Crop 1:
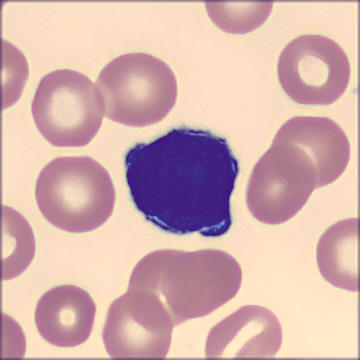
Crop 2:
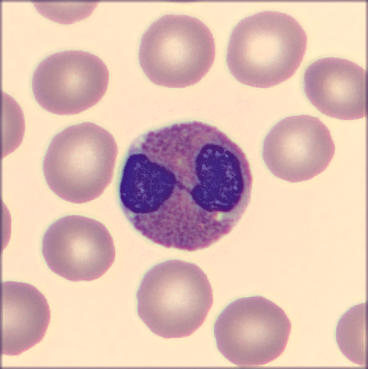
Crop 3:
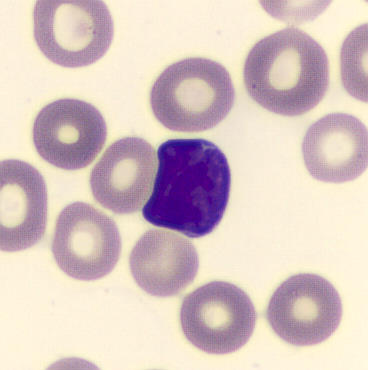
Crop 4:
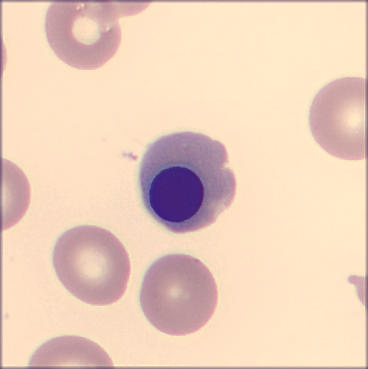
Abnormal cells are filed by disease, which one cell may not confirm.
Stained blood films; one typed cell per picture, not always from one patient.
Crop 1: Sézary cell
Crop 2: eosinophil
Crop 3: chronic lymphocytic leukemia cell
Crop 4: erythroblast